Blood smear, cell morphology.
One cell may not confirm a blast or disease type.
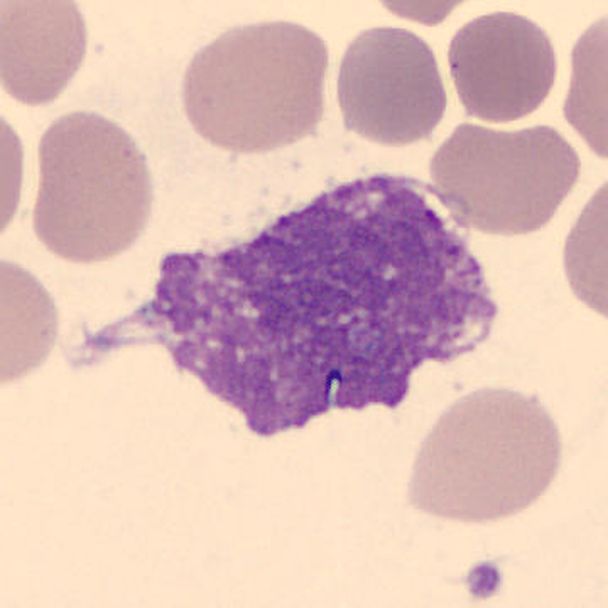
Cell type: lysed cell.